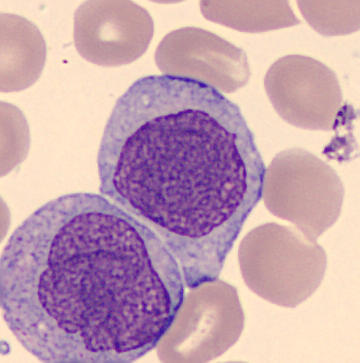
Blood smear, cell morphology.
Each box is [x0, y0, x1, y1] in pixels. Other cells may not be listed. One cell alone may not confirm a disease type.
[1, 191, 184, 362]: monoblast
[94, 72, 263, 282]: monoblast